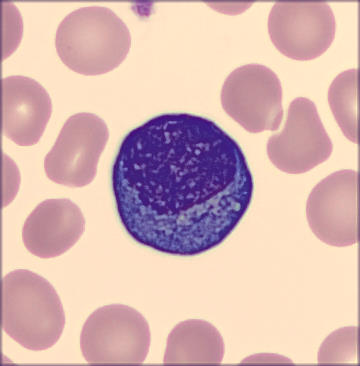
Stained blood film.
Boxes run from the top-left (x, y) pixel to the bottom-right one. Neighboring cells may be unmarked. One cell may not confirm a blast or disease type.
(108, 110) to (254, 259): hyperbasophilic/activated lymphocyte